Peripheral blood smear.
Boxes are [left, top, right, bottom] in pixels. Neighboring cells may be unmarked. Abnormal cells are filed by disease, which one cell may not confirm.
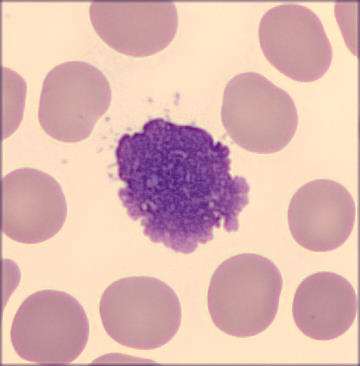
Lysed cell: [111, 116, 247, 254]